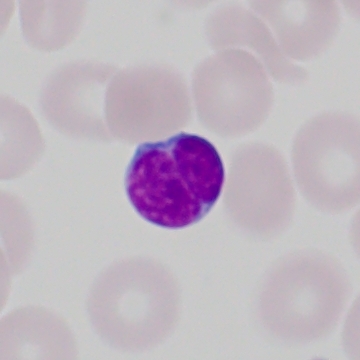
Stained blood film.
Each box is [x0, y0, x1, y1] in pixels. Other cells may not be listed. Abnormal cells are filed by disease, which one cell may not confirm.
[122, 129, 228, 232]: follicular lymphoma cell